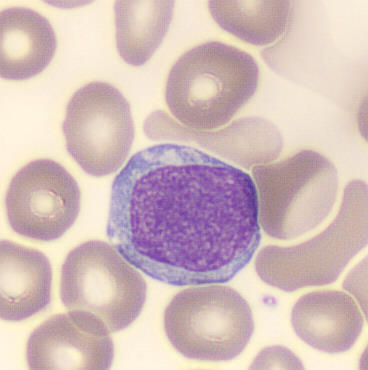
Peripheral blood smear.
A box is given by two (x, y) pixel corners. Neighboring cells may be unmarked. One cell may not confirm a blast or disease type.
Undifferentiated blast: (103, 140)-(262, 287)